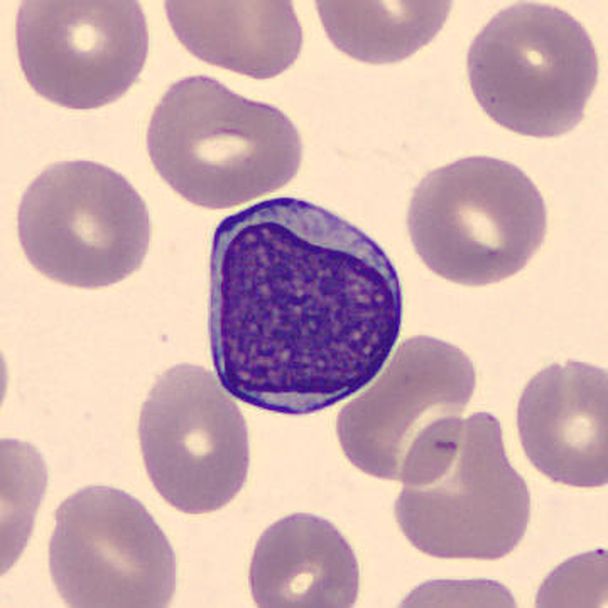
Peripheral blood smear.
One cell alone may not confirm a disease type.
Marginal zone lymphoma cell.